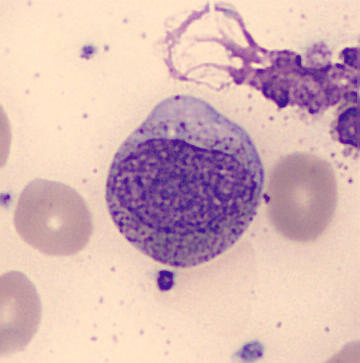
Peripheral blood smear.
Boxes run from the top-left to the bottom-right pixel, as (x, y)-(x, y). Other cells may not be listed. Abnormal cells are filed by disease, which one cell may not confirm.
Monocyte: (103, 98)-(264, 268)